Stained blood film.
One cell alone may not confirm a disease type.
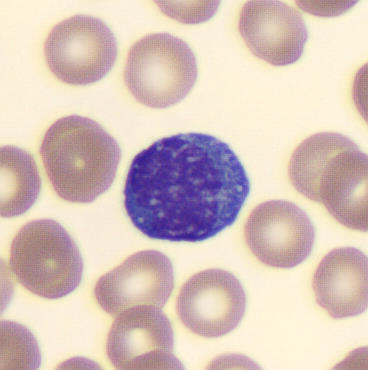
The cell is a hyperbasophilic/activated lymphocyte.